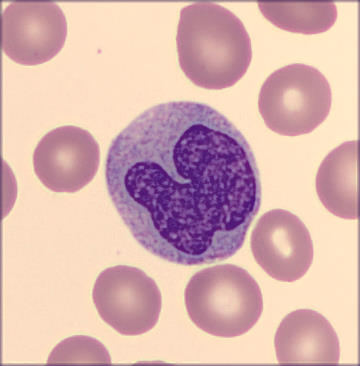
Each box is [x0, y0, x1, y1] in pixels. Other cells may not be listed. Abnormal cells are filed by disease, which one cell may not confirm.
Blood smear, cell morphology.
Monocyte: [103, 100, 263, 268]